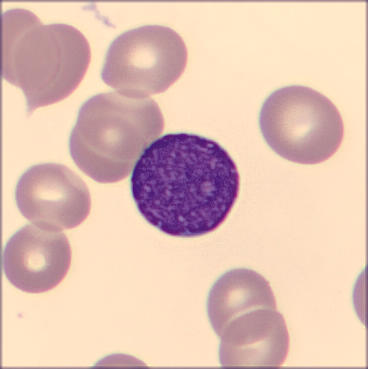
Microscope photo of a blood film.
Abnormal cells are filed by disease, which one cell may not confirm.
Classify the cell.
This is a lymphoblast.